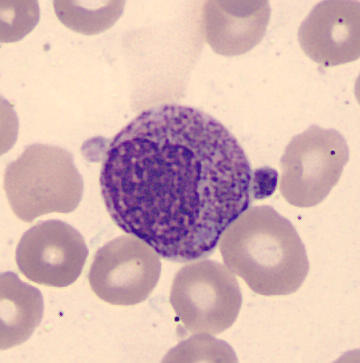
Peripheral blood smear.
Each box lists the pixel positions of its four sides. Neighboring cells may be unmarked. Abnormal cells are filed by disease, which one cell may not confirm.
Myelocyte: left=99, top=102, right=251, bottom=262